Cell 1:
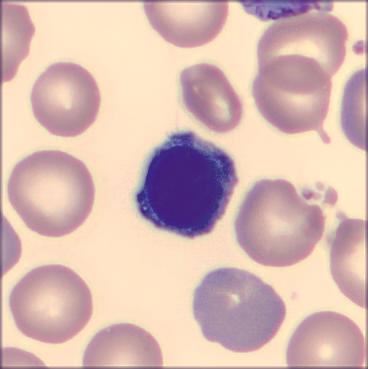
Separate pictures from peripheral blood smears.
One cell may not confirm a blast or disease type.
Erythroblast.
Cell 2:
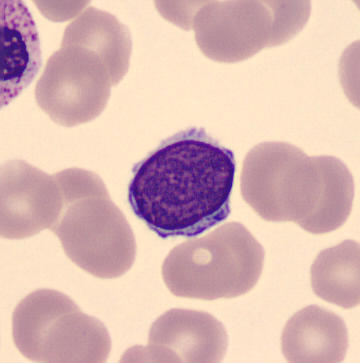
Marginal zone lymphoma cell.